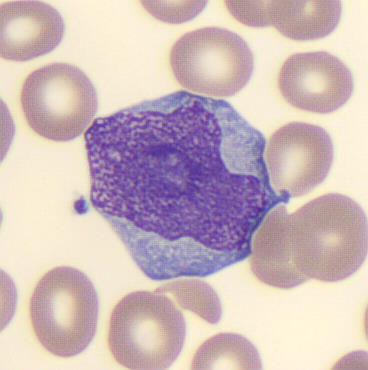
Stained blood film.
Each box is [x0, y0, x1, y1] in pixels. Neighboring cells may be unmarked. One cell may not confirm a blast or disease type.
[82, 83, 277, 285]: undifferentiated blast